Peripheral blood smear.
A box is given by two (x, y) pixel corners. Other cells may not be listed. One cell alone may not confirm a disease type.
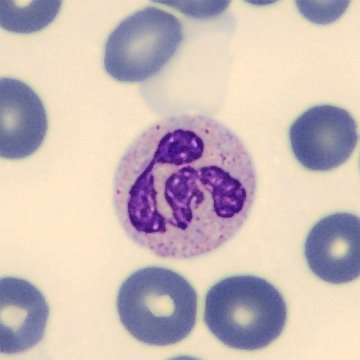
Neutrophil: (111, 113)-(259, 262)